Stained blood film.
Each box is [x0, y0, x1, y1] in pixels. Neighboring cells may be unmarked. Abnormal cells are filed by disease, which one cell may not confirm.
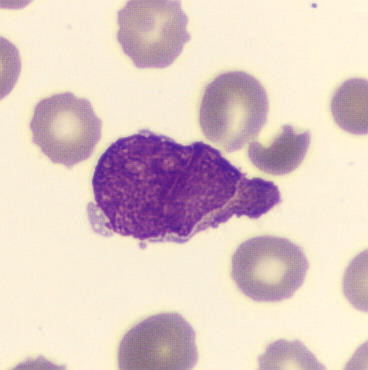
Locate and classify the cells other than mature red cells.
Acute promyelocytic leukemia (AML-M3) cell: [85, 127, 271, 247]